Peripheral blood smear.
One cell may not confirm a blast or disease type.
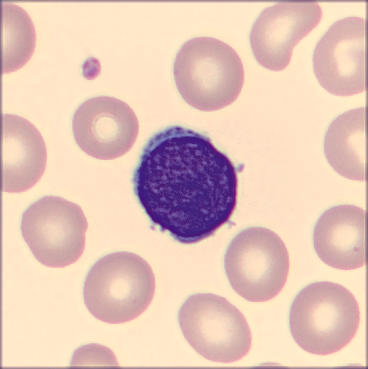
Sézary cell.